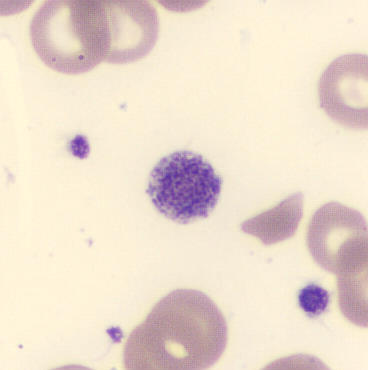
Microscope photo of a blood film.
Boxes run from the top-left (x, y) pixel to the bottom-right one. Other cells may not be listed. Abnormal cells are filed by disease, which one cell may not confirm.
(143, 147) to (226, 225): giant platelet